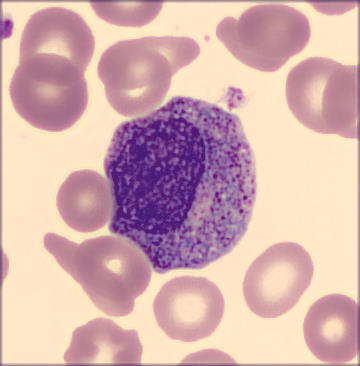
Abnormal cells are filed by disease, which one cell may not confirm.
Blood smear, cell morphology.
Classified as a promyelocyte.